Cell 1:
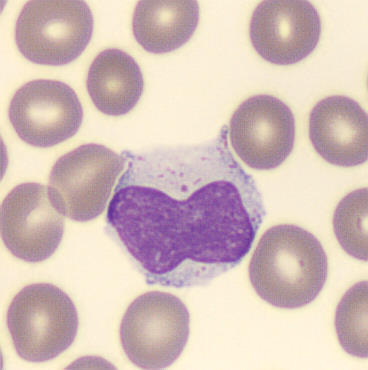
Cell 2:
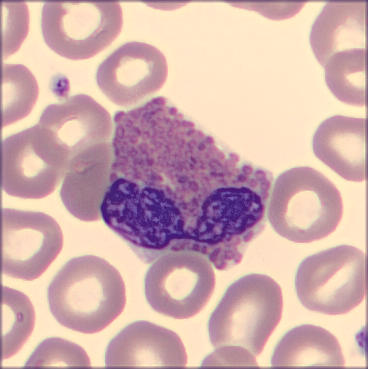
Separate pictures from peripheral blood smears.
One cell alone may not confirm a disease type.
Cell 1: large granular lymphocyte
Cell 2: eosinophil